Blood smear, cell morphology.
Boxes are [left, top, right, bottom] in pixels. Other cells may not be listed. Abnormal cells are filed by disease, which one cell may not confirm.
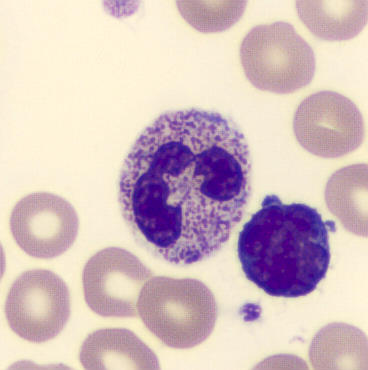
[115, 106, 256, 267]: neutrophil